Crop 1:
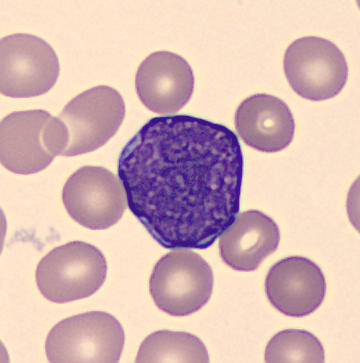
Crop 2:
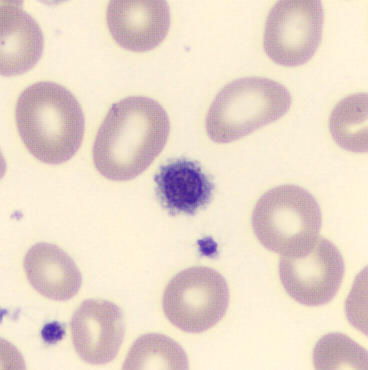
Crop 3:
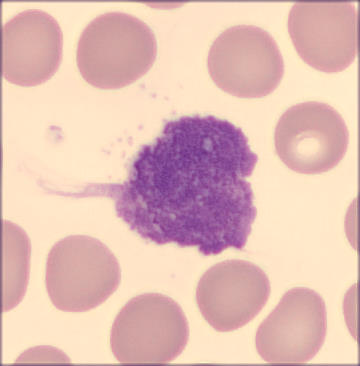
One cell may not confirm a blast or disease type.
Stained blood films; one typed cell per picture, not always from one patient.
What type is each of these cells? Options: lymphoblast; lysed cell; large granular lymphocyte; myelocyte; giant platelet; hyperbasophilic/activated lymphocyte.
Crop 1: lymphoblast
Crop 2: giant platelet
Crop 3: lysed cell